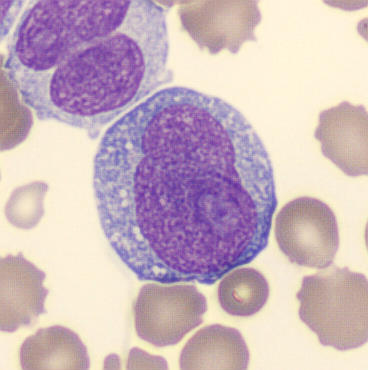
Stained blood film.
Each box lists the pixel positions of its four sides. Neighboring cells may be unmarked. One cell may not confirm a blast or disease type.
left=90, top=80, right=280, bottom=287: monoblast